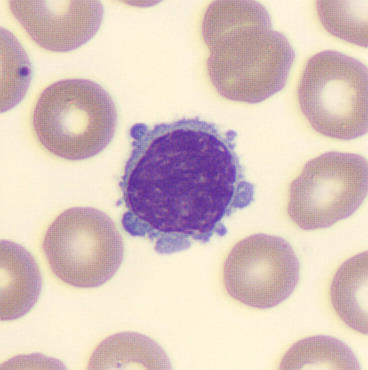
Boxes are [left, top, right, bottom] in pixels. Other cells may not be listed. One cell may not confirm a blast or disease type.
Peripheral blood smear.
[117, 112, 250, 256]: marginal zone lymphoma cell